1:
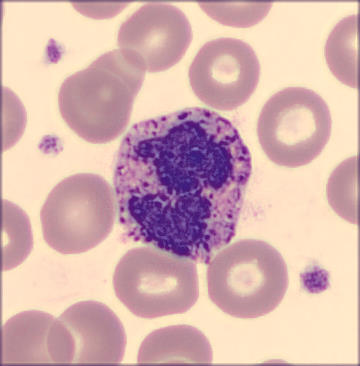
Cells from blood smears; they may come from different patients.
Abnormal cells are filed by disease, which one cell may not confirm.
Basophil.
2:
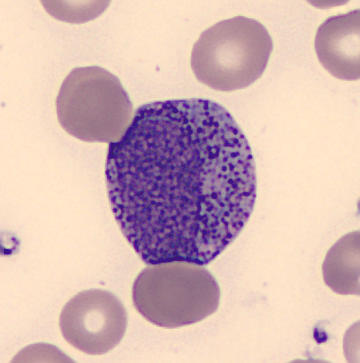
Promyelocyte.
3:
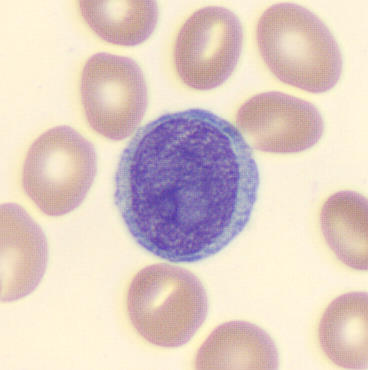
Mantle cell lymphoma cell.